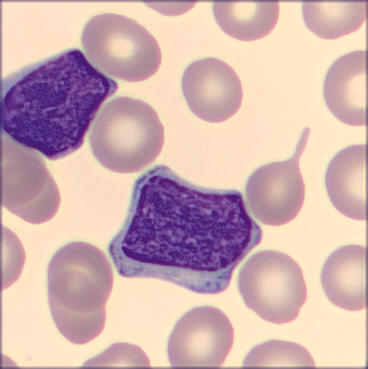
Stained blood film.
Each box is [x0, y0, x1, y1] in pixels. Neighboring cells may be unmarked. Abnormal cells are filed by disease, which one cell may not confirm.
Chronic lymphocytic leukemia cell: [105, 162, 260, 296]